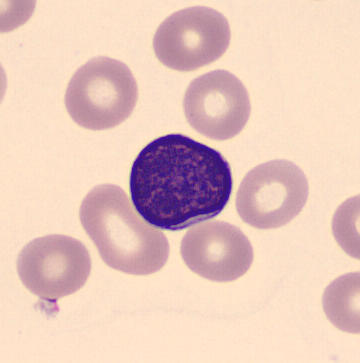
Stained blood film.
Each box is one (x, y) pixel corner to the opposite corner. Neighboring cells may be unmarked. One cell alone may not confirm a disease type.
Lymphocyte: (126, 132) to (232, 231)